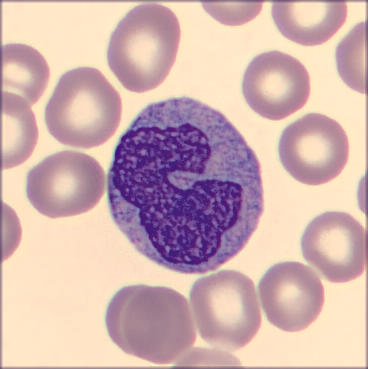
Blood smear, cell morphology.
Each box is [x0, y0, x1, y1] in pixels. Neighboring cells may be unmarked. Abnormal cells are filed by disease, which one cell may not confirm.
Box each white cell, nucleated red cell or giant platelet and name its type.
Monocyte: [104, 96, 265, 276]